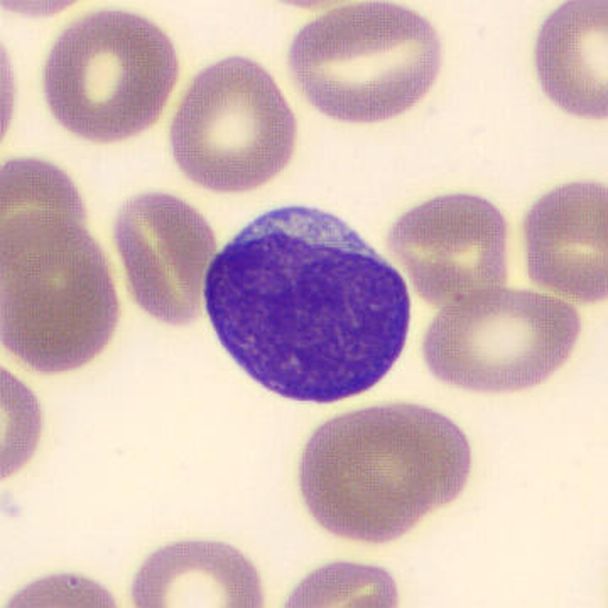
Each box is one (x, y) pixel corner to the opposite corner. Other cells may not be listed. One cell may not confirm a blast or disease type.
Peripheral blood smear.
(203, 200) to (414, 409): undifferentiated blast